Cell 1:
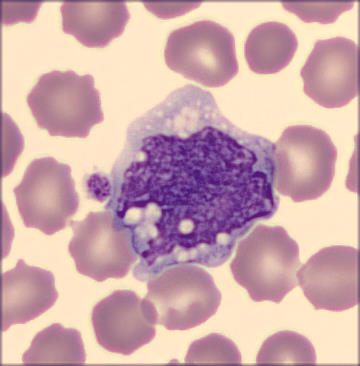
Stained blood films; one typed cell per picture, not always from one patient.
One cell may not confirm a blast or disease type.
Monocyte.
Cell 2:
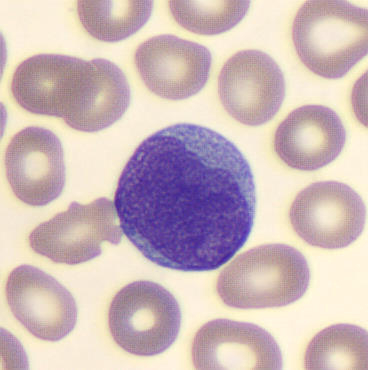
Myeloblast.